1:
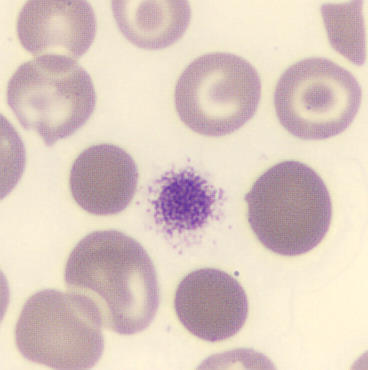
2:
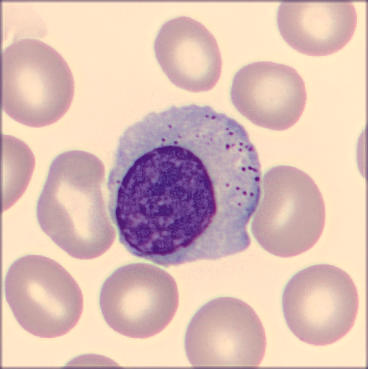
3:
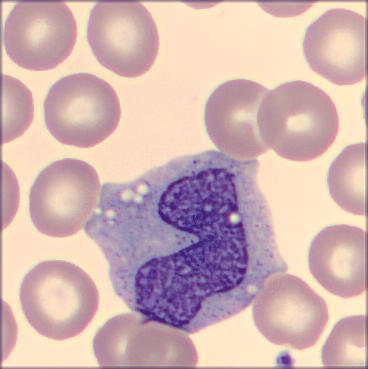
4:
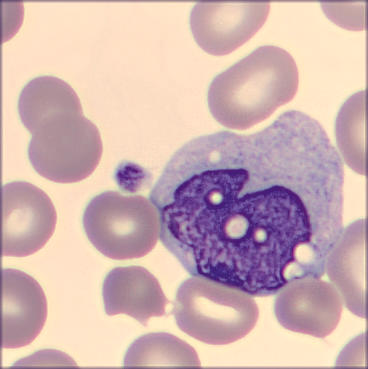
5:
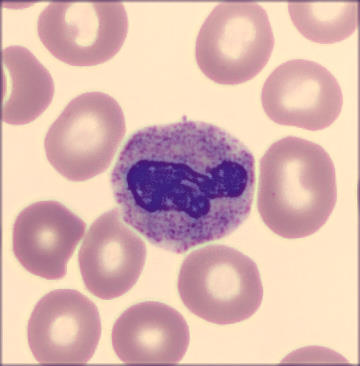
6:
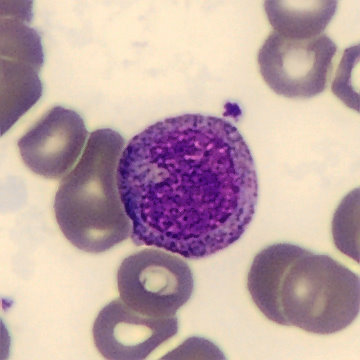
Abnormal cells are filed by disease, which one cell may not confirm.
Cells from blood smears; they may come from different patients.
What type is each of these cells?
1: giant platelet
2: large granular lymphocyte
3: monocyte
4: monocyte
5: neutrophil
6: metamyelocyte